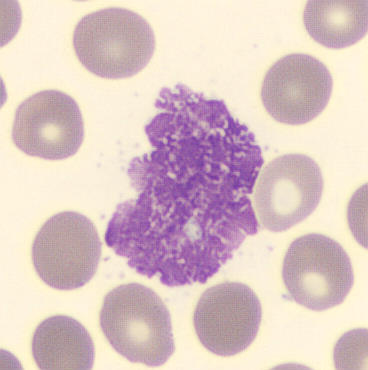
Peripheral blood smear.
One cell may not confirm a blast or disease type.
Classified as a lysed cell.